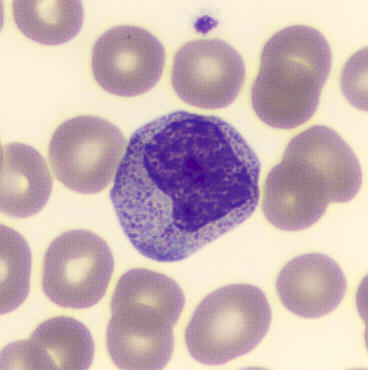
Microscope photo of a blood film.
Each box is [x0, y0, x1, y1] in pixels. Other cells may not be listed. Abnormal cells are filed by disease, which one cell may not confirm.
[108, 109, 263, 264]: myelocyte